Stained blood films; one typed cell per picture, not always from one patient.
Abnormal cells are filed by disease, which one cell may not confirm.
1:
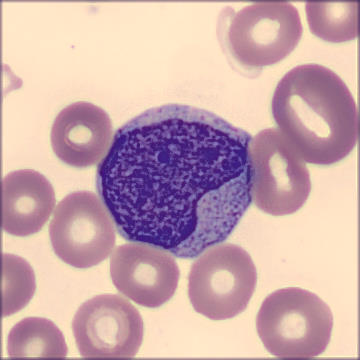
Acute promyelocytic leukemia (AML-M3) cell.
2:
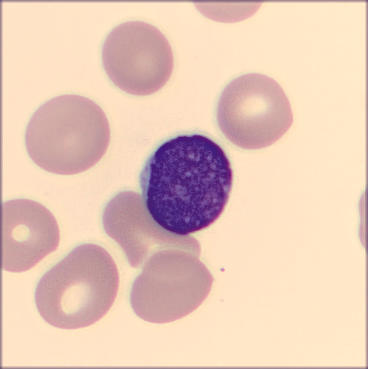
Lymphoblast.